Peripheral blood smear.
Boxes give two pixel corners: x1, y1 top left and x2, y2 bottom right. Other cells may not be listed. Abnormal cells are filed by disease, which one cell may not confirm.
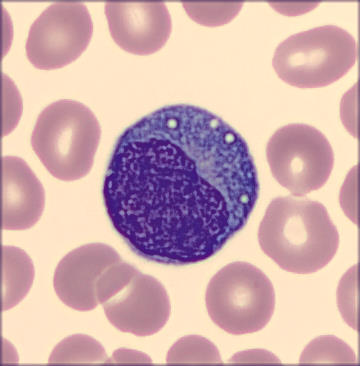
x1=100 y1=102 x2=260 y2=267: hyperbasophilic/activated lymphocyte